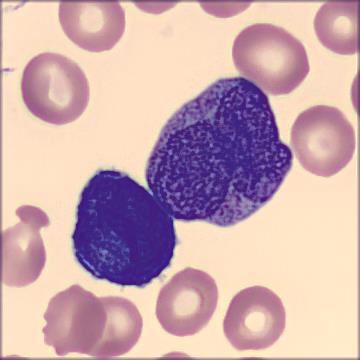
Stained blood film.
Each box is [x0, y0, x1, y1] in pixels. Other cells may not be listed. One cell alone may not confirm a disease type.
Acute promyelocytic leukemia (AML-M3) cell: [71, 166, 177, 288]
Acute promyelocytic leukemia (AML-M3) cell: [145, 76, 293, 228]